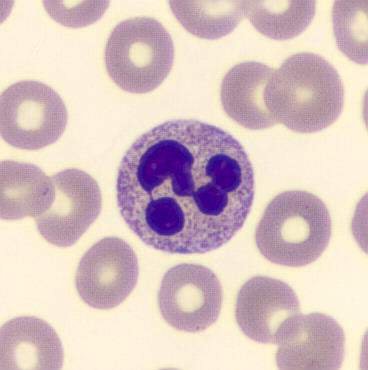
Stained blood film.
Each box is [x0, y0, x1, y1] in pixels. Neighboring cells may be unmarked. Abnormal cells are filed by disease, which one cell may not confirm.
Neutrophil: [114, 116, 259, 259]